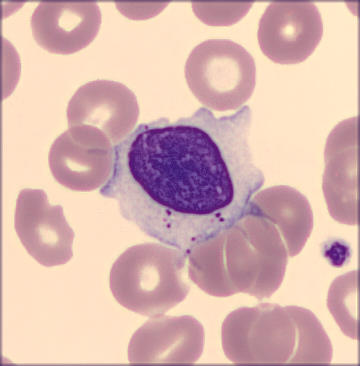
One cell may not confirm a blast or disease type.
Peripheral blood smear.
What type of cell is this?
The cell is a large granular lymphocyte.